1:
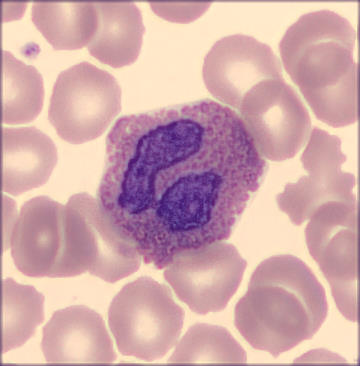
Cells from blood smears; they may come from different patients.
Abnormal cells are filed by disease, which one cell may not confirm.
Eosinophil.
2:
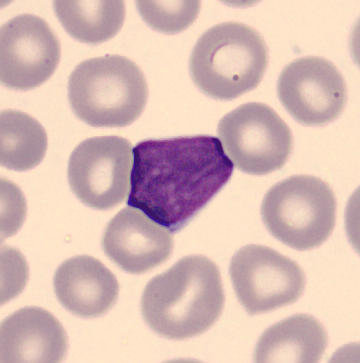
Follicular lymphoma cell.
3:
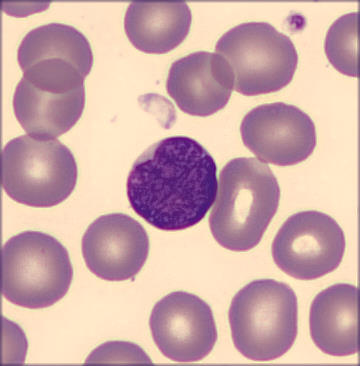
Follicular lymphoma cell.
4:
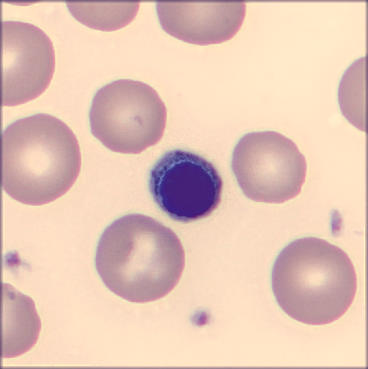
Erythroblast.